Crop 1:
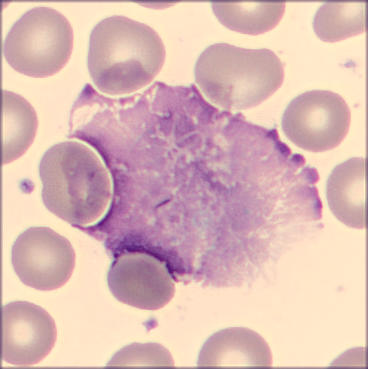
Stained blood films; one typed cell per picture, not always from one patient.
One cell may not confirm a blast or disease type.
Lysed cell.
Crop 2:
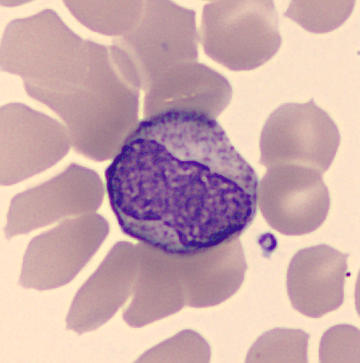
Metamyelocyte.
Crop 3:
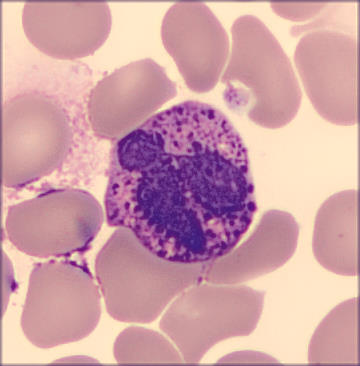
Basophil.